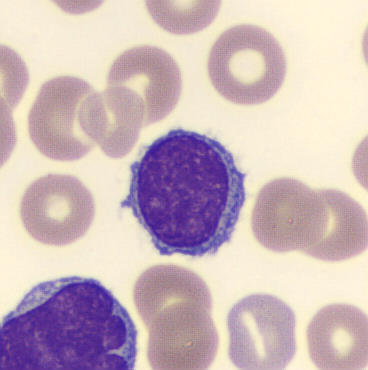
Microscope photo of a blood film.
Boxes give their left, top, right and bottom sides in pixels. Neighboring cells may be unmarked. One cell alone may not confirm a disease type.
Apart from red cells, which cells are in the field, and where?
Marginal zone lymphoma cell: left=6, top=262, right=151, bottom=370
Marginal zone lymphoma cell: left=125, top=125, right=247, bottom=261